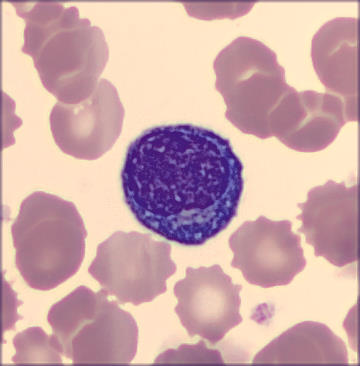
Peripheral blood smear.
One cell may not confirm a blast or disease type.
This is a hyperbasophilic/activated lymphocyte.